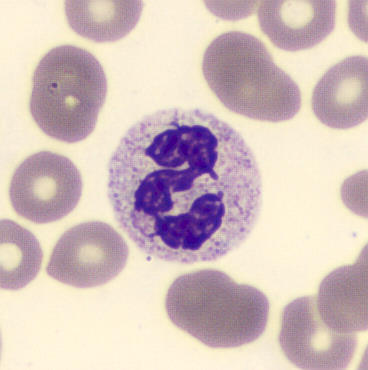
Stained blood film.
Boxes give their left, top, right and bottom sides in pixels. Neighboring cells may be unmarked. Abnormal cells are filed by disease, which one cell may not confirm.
left=104, top=105, right=263, bottom=266: neutrophil